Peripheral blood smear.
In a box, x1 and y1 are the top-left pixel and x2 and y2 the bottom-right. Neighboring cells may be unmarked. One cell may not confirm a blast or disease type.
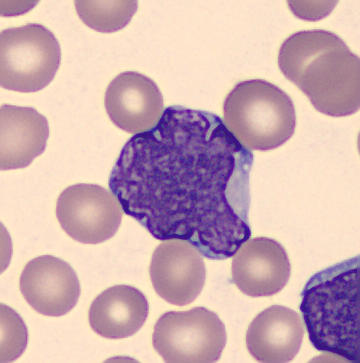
Lymphoblast: x1=107 y1=104 x2=254 y2=261